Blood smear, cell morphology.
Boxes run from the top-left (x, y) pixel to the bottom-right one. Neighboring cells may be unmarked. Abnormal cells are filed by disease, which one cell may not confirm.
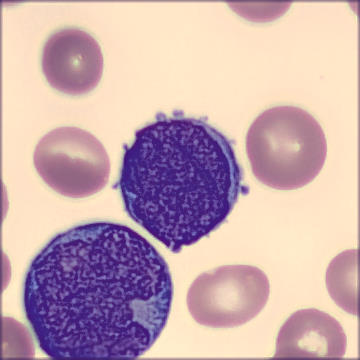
Undifferentiated blast: (21, 219) to (175, 360)
Undifferentiated blast: (117, 107) to (242, 252)